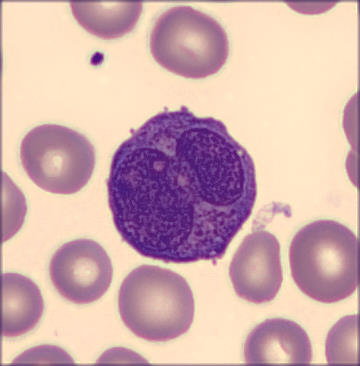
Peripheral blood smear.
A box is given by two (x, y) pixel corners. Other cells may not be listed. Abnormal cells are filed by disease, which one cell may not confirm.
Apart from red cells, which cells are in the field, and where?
Acute promyelocytic leukemia (AML-M3) cell: (104, 107)-(257, 265)